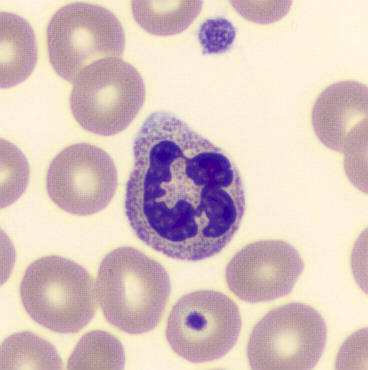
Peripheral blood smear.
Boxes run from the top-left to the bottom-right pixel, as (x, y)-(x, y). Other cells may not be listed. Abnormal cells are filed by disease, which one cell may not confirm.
(124, 111)-(248, 263): neutrophil